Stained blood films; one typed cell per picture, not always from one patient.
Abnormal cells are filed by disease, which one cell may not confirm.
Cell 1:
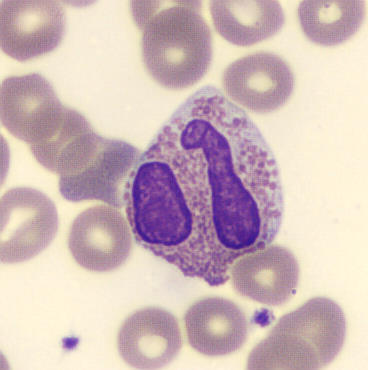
Eosinophil.
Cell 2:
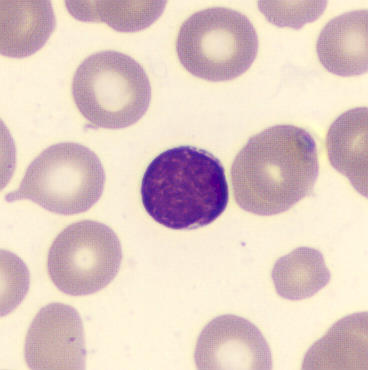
Lymphocyte.
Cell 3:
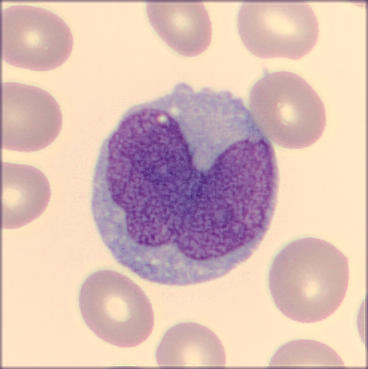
Monoblast.
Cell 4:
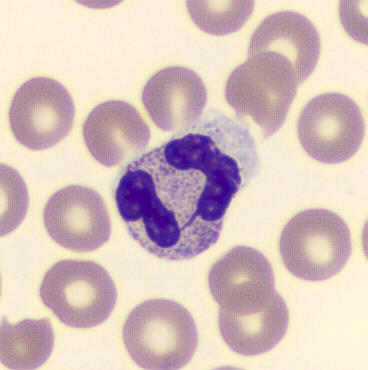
Neutrophil.